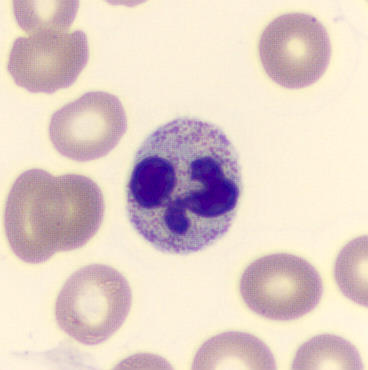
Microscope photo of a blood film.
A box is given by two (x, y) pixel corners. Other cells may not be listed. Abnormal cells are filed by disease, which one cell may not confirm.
Neutrophil: (124, 115)-(247, 260)